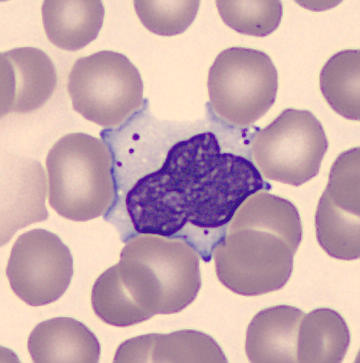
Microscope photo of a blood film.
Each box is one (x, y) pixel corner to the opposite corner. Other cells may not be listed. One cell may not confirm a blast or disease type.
Large granular lymphocyte: (107, 116) to (260, 261)